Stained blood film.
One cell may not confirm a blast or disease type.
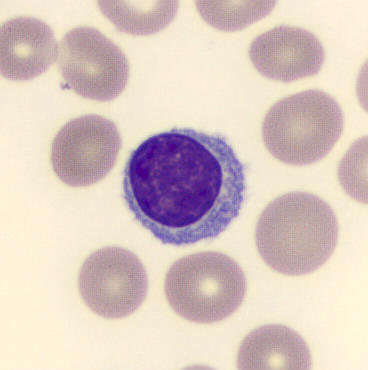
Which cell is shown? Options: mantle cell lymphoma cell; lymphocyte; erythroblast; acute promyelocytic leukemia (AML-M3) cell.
This is a lymphocyte.